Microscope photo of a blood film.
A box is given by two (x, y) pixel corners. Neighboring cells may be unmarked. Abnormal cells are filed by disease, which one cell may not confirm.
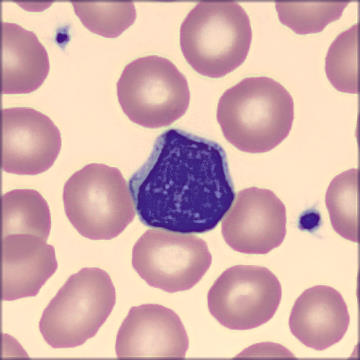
Chronic lymphocytic leukemia cell: (127, 126)-(236, 234)